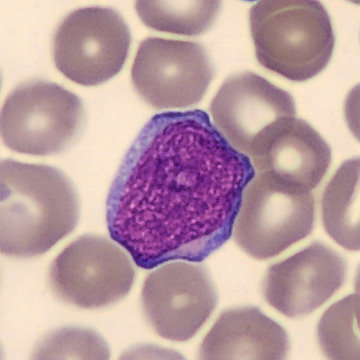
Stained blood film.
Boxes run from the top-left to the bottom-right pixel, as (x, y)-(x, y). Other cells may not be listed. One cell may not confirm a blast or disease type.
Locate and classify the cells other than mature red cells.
Undifferentiated blast: (100, 104)-(254, 271)